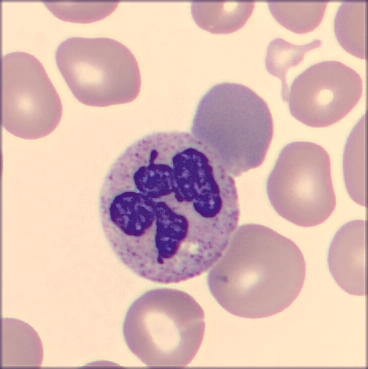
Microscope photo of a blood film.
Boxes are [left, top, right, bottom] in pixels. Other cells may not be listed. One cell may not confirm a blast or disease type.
[97, 130, 240, 285]: neutrophil